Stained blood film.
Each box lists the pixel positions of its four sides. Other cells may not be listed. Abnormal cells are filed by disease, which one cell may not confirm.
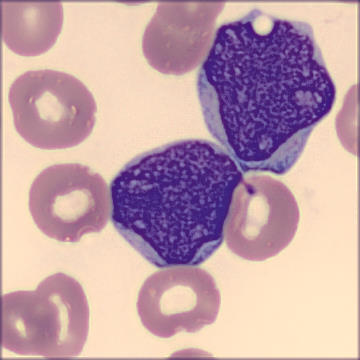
Undifferentiated blast: left=107, top=138, right=241, bottom=268
Undifferentiated blast: left=195, top=6, right=335, bottom=175